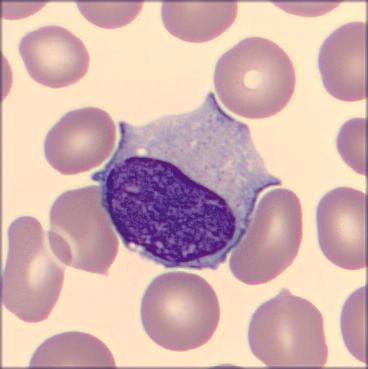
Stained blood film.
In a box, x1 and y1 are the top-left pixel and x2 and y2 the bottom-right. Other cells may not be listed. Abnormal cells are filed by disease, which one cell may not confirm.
x1=99 y1=97 x2=270 y2=273: hyperbasophilic/activated lymphocyte